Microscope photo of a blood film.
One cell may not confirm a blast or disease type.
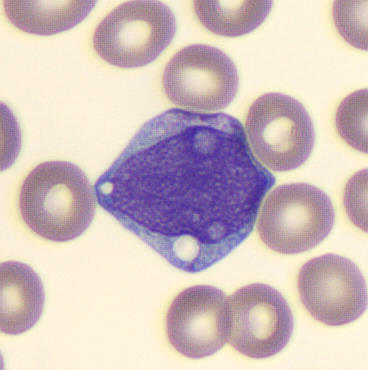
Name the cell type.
The cell is a myeloblast.